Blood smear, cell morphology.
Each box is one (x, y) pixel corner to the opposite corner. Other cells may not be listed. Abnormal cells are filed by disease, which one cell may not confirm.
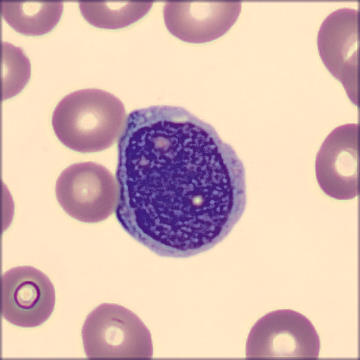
(109, 103) to (247, 259): acute promyelocytic leukemia (AML-M3) cell